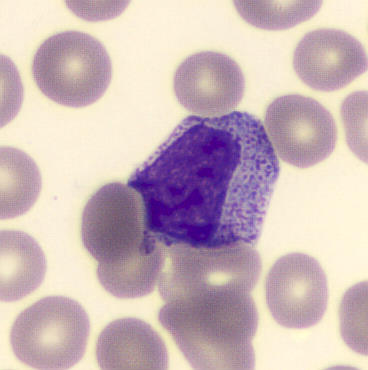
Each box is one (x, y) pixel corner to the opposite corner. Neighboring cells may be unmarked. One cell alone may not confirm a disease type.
Blood smear, cell morphology.
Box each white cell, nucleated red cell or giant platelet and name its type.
Myelocyte: (127, 105) to (282, 252)